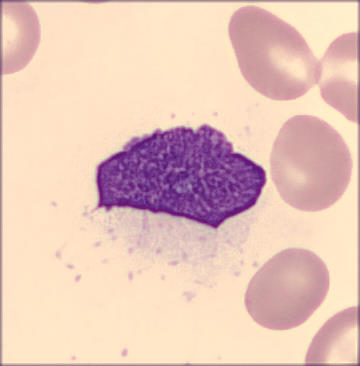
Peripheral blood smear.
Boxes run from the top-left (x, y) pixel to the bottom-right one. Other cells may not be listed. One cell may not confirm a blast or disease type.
(93, 123) to (262, 229): lysed cell